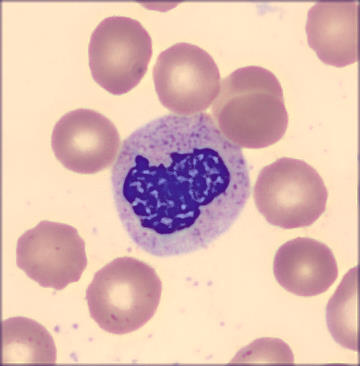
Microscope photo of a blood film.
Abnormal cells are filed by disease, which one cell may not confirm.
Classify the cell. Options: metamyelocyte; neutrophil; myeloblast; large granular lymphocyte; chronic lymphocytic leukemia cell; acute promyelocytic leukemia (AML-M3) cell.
Neutrophil.